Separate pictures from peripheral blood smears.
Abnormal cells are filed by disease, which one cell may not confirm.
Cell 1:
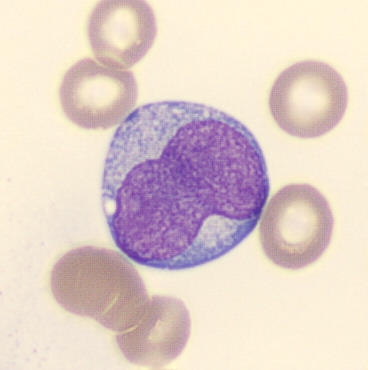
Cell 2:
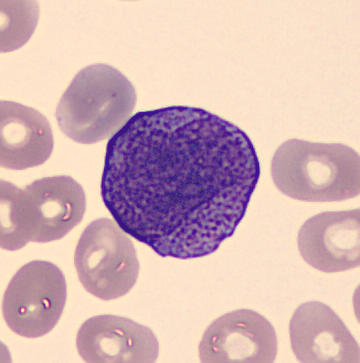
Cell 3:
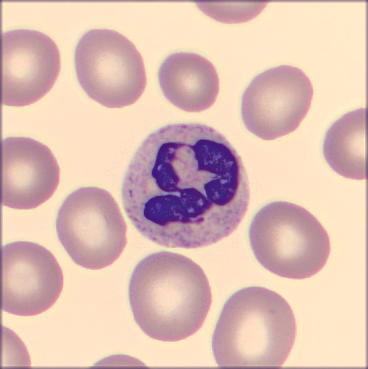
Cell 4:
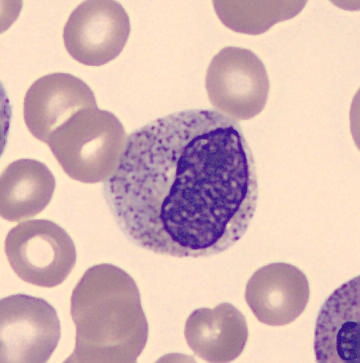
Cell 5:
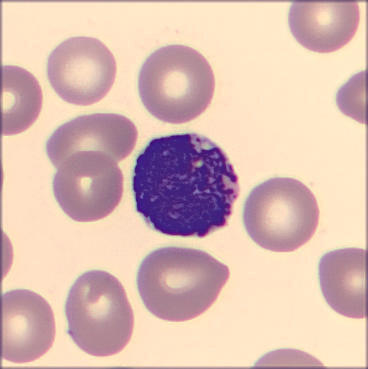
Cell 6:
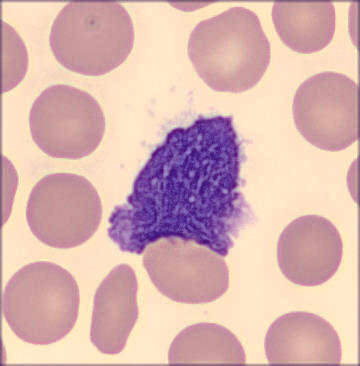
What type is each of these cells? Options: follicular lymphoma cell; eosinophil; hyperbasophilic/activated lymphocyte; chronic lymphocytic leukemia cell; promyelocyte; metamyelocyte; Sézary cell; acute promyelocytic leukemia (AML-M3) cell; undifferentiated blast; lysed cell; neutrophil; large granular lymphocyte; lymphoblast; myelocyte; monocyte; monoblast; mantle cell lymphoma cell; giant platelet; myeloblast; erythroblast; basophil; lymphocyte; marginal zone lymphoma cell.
Cell 1: monoblast
Cell 2: acute promyelocytic leukemia (AML-M3) cell
Cell 3: neutrophil
Cell 4: metamyelocyte
Cell 5: basophil
Cell 6: lysed cell